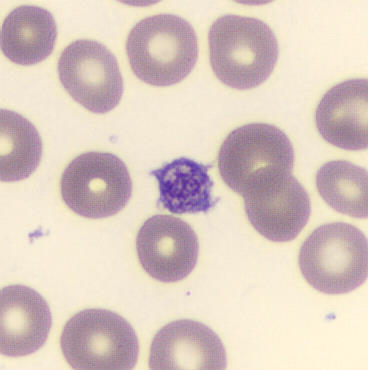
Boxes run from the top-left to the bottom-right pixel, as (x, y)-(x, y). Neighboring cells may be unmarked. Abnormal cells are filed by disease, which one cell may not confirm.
Blood smear, cell morphology.
Giant platelet: (150, 156)-(216, 214)